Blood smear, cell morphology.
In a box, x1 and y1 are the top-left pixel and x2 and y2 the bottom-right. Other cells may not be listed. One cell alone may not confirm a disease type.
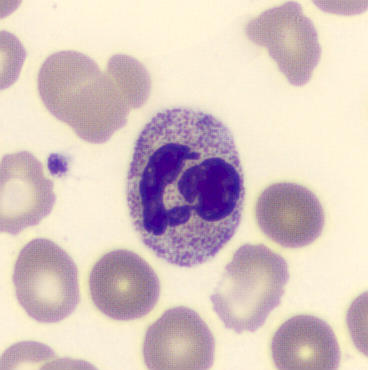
Neutrophil: x1=123 y1=106 x2=249 y2=268